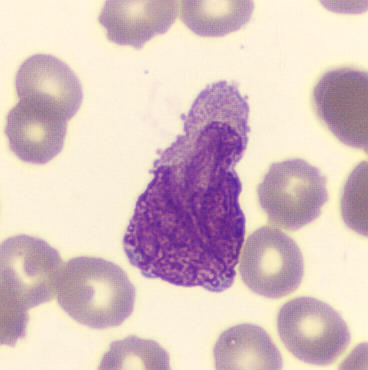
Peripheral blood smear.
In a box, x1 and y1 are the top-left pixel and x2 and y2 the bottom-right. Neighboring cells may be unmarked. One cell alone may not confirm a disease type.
Acute promyelocytic leukemia (AML-M3) cell: x1=121 y1=81 x2=254 y2=296